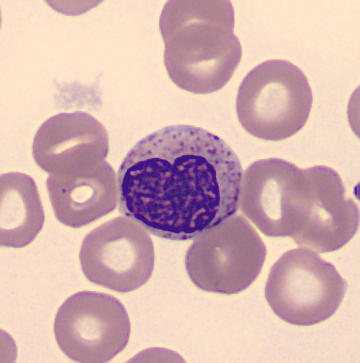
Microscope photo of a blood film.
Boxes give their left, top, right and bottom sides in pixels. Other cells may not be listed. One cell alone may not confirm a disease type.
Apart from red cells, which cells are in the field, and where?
Metamyelocyte: left=116, top=123, right=242, bottom=242